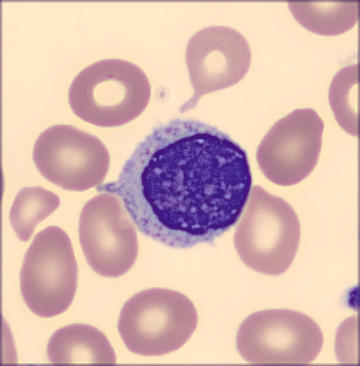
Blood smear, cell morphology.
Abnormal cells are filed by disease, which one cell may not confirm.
Classified as a lymphocyte.